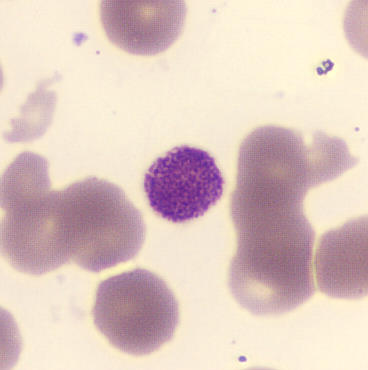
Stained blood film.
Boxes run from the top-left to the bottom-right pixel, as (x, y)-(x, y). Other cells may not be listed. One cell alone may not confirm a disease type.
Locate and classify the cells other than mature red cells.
Giant platelet: (142, 142)-(226, 223)